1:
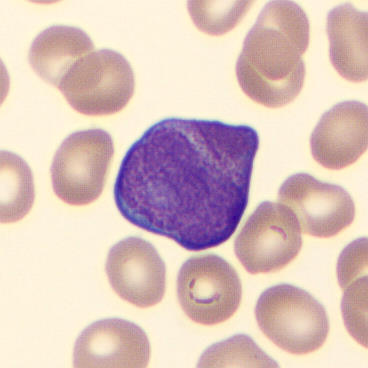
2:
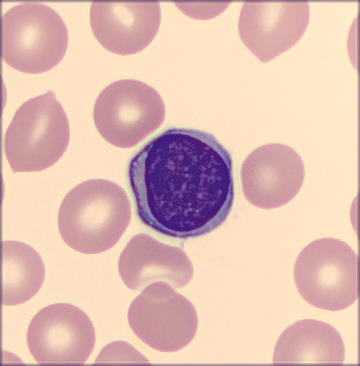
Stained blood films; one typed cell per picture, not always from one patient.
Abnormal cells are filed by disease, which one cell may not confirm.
1: acute promyelocytic leukemia (AML-M3) cell
2: lymphocyte